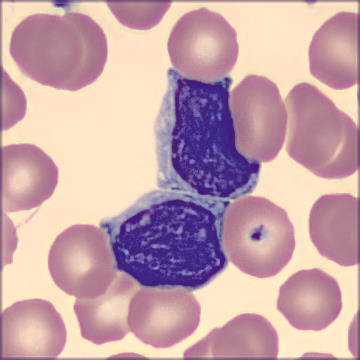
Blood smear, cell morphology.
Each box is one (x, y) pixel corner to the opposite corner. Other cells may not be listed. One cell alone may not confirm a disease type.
(101, 188) to (229, 290): chronic lymphocytic leukemia cell
(152, 72) to (259, 202): chronic lymphocytic leukemia cell